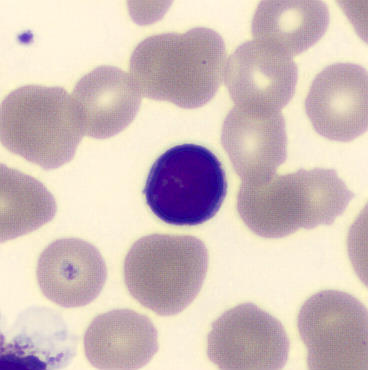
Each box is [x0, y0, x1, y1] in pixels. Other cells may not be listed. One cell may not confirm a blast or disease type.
Stained blood film.
Chronic lymphocytic leukemia cell: [140, 138, 228, 228]